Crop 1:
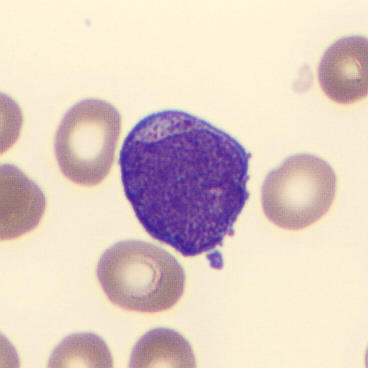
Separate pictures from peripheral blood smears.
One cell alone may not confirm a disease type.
Acute promyelocytic leukemia (AML-M3) cell.
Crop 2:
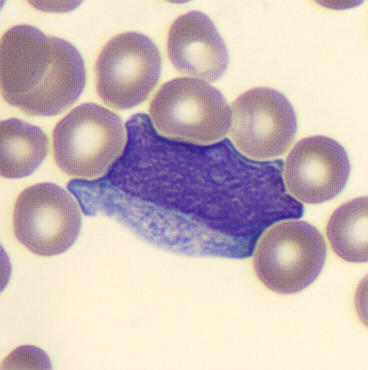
Undifferentiated blast.